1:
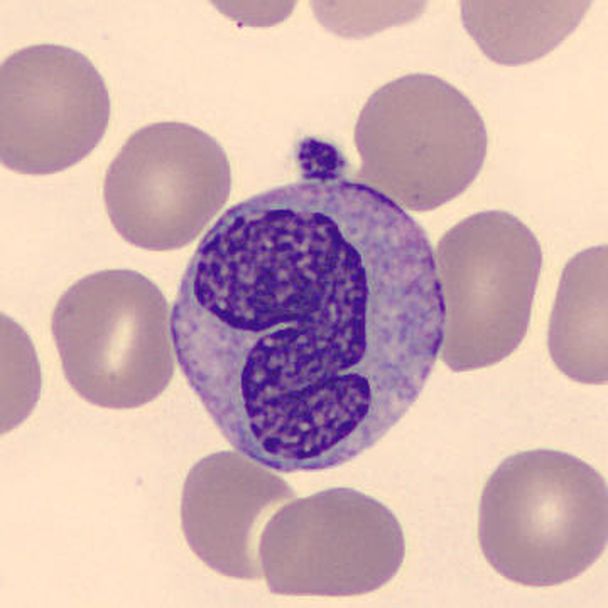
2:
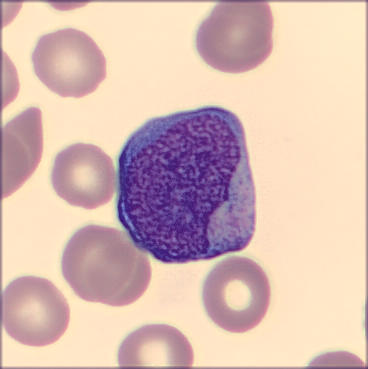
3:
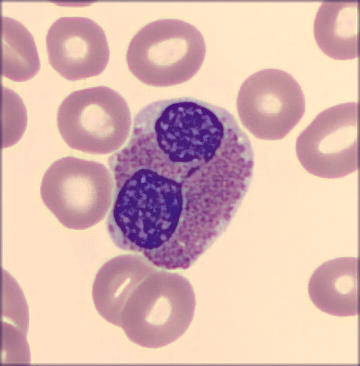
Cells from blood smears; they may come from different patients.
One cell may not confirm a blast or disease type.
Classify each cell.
1: monocyte
2: myeloblast
3: eosinophil